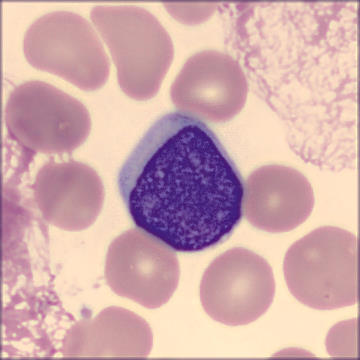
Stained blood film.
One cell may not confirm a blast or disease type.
Classified as an undifferentiated blast.